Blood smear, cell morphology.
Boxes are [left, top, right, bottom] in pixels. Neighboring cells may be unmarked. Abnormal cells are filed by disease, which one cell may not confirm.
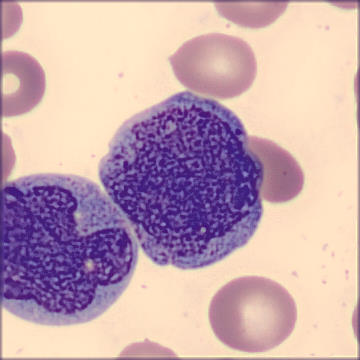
[0, 161, 131, 341]: monocyte
[98, 90, 266, 271]: acute promyelocytic leukemia (AML-M3) cell